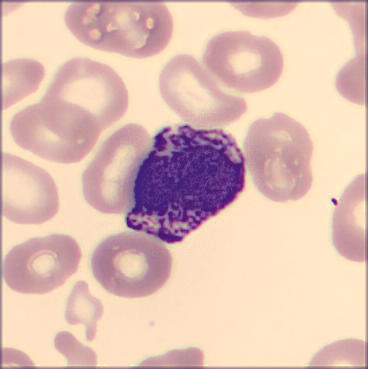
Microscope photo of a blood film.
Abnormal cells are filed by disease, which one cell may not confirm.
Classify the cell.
The cell is a basophil.